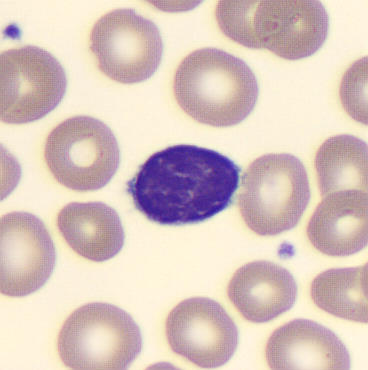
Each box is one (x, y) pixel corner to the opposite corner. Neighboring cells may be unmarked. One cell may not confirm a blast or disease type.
Stained blood film.
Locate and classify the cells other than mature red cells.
Chronic lymphocytic leukemia cell: (126, 138) to (244, 228)